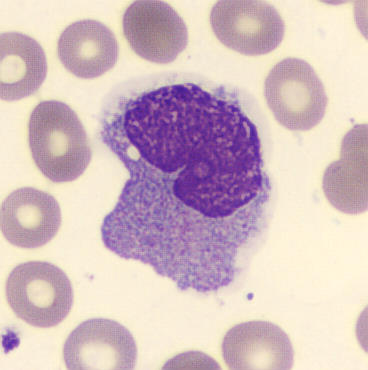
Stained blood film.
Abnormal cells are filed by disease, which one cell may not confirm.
This is a monocyte.